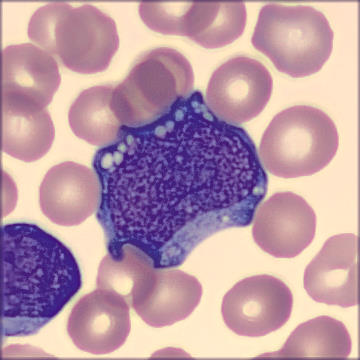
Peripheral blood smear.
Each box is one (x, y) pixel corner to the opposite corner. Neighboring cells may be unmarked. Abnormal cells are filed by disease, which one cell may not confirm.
Monocyte: (0, 223) to (79, 320)
Lymphoblast: (90, 93) to (265, 270)